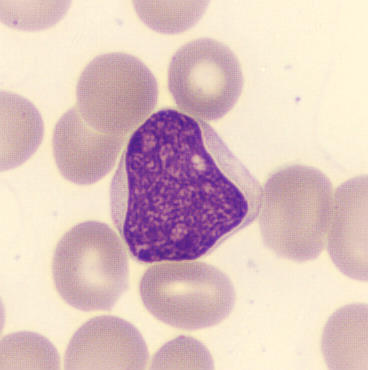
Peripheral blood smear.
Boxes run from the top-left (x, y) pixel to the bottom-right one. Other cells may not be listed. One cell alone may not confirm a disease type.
(109, 109) to (261, 264): myeloblast